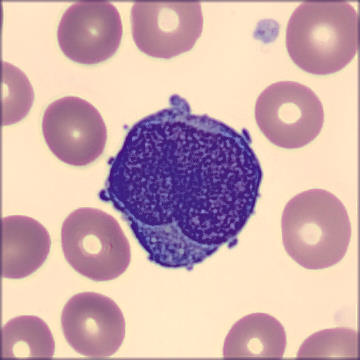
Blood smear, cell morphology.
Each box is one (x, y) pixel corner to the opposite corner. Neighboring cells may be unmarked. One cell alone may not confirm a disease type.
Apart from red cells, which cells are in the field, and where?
Acute promyelocytic leukemia (AML-M3) cell: (99, 96) to (264, 271)